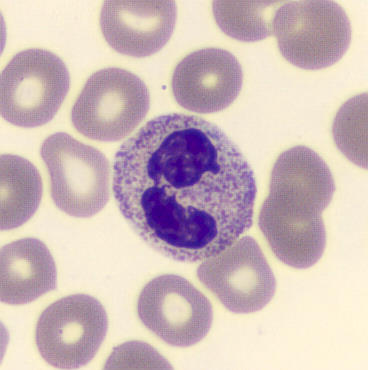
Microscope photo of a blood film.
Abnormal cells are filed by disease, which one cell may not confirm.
Classified as a neutrophil.